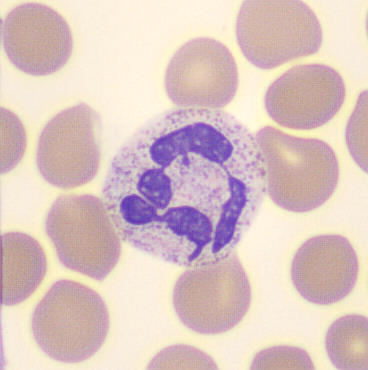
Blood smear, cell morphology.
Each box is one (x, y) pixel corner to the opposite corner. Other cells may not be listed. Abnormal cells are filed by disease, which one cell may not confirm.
(100, 105) to (269, 269): neutrophil